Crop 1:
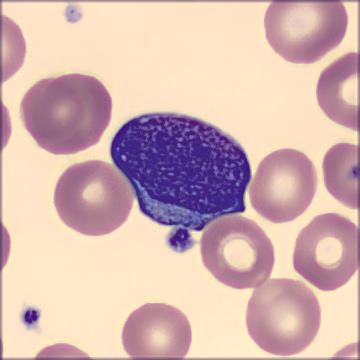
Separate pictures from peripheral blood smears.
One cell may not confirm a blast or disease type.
Undifferentiated blast.
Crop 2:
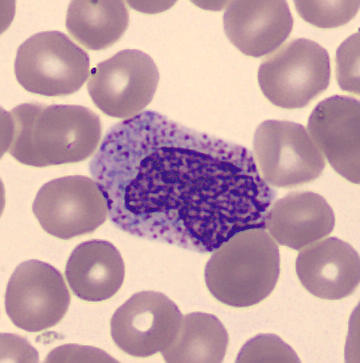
Myelocyte.
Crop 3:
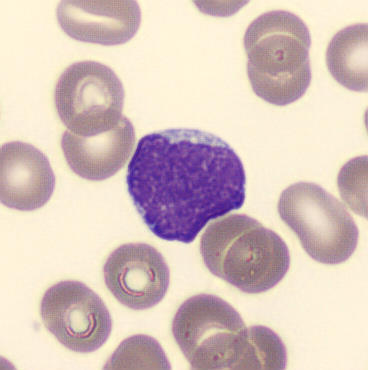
Lymphoblast.